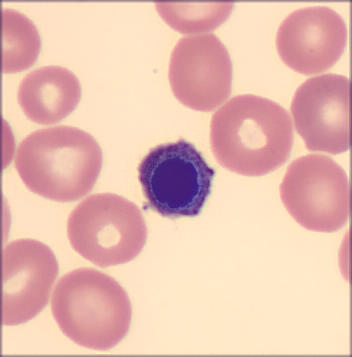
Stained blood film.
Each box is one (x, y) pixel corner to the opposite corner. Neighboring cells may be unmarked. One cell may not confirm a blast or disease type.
Erythroblast: (136, 140) to (216, 218)